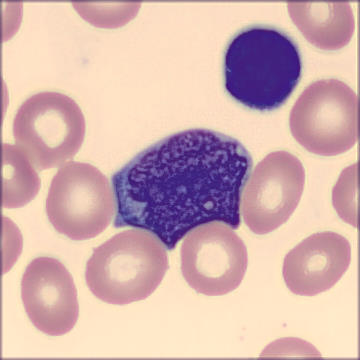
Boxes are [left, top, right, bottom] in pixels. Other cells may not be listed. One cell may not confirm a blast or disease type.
Peripheral blood smear.
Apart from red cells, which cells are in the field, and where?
Undifferentiated blast: [110, 125, 253, 249]
Lymphocyte: [215, 17, 286, 116]